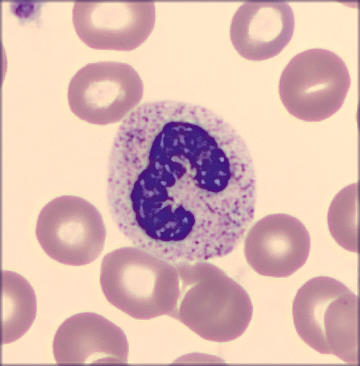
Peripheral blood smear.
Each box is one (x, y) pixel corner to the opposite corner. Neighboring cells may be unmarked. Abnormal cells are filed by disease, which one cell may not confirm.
Neutrophil: (104, 97) to (257, 263)